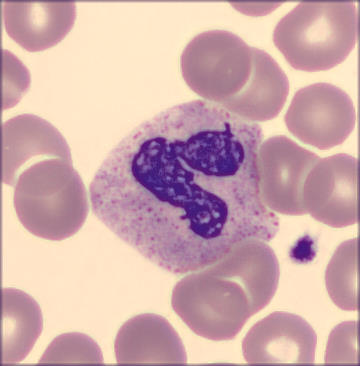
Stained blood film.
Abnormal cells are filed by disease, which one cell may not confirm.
The cell is a neutrophil.